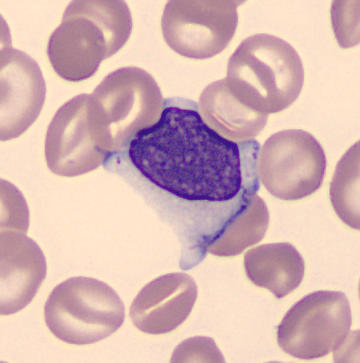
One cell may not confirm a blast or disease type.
Peripheral blood smear.
Classified as a hyperbasophilic/activated lymphocyte.